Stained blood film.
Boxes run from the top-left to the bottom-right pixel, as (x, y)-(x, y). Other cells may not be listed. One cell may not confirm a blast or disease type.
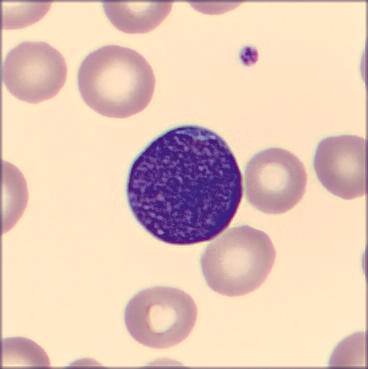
(124, 123)-(243, 247): lymphoblast